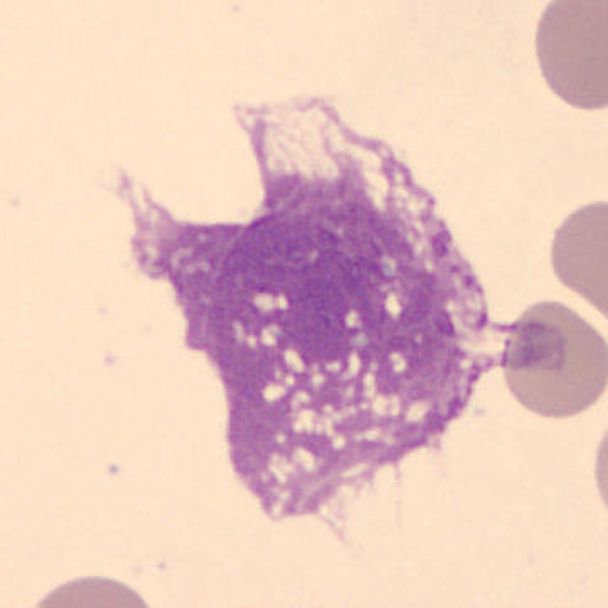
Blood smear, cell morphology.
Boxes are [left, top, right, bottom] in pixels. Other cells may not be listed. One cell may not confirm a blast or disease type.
Lysed cell: [154, 92, 488, 545]